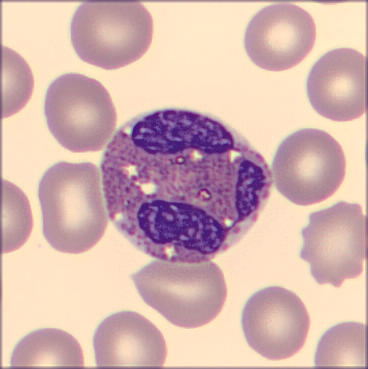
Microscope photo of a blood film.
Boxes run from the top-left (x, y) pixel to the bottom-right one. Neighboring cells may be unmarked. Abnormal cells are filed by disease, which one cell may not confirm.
Eosinophil: (99, 104) to (272, 263)